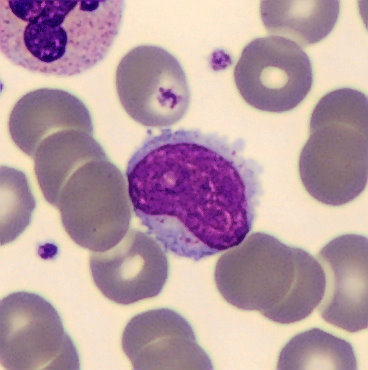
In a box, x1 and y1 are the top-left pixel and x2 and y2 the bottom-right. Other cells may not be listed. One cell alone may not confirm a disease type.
Stained blood film.
Lymphocyte: x1=123 y1=125 x2=262 y2=262